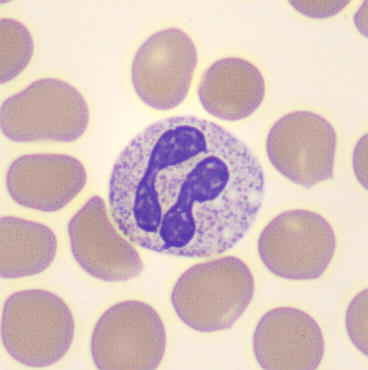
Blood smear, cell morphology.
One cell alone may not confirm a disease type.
Cell type: neutrophil.